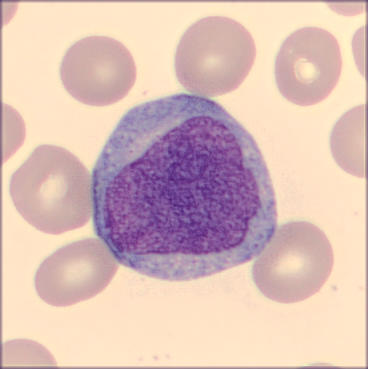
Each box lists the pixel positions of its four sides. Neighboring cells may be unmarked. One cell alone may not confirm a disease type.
Peripheral blood smear.
left=88, top=89, right=274, bottom=286: monoblast